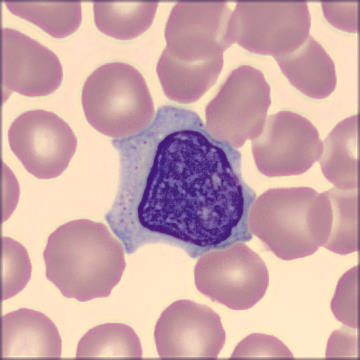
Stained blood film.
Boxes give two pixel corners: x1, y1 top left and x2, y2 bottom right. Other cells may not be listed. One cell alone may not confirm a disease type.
x1=104 y1=105 x2=252 y2=259: large granular lymphocyte